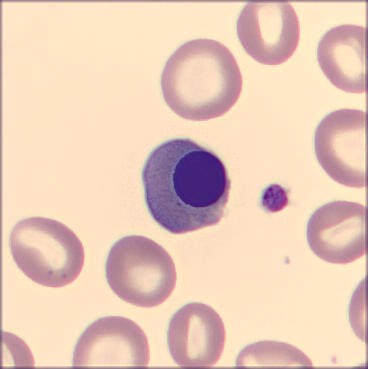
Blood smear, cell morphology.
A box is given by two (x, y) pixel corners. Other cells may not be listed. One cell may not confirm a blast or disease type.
Erythroblast: (141, 135)-(229, 234)